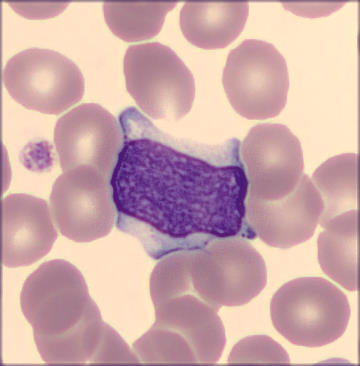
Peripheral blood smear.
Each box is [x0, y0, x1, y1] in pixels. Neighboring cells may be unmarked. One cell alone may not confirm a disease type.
[107, 108, 247, 261]: hyperbasophilic/activated lymphocyte